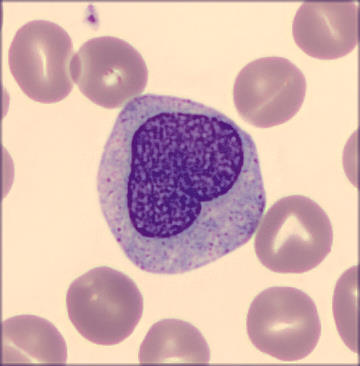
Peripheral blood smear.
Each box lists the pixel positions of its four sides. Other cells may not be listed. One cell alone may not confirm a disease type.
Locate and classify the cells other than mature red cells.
Monocyte: left=92, top=90, right=268, bottom=276